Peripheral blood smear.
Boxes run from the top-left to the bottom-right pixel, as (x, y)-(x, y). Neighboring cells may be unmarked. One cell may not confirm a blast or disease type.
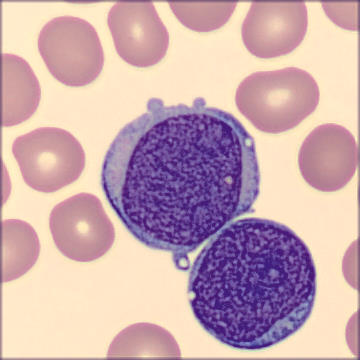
Undifferentiated blast: (100, 96)-(260, 253)
Undifferentiated blast: (187, 215)-(320, 350)